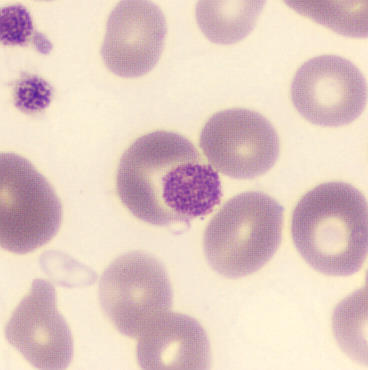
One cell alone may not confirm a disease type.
Microscope photo of a blood film.
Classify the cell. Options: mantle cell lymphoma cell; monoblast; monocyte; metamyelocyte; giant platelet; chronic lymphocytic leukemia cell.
This is a giant platelet.